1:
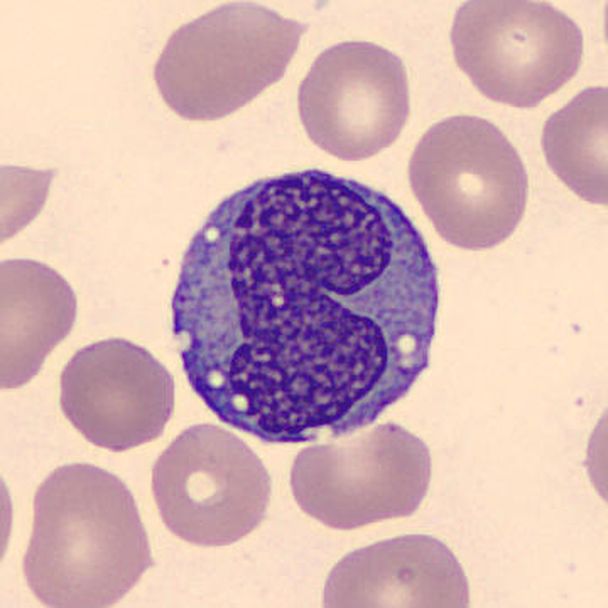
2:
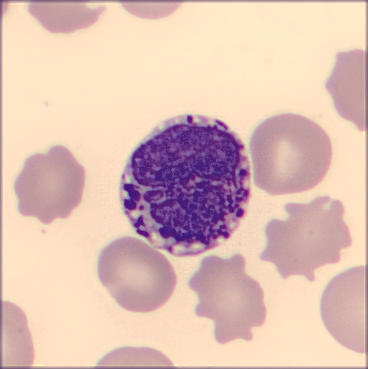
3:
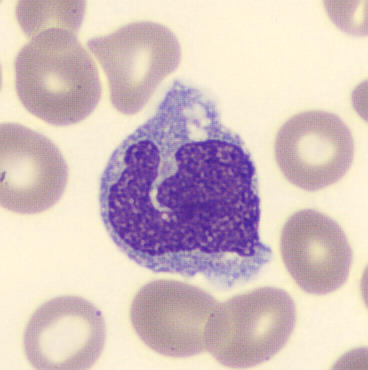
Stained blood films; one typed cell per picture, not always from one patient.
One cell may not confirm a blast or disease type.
1: monocyte
2: basophil
3: monocyte